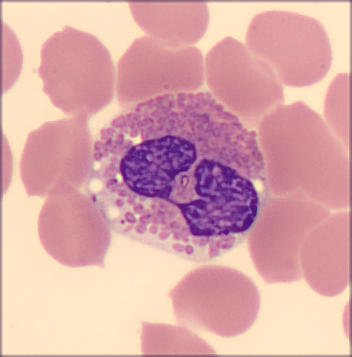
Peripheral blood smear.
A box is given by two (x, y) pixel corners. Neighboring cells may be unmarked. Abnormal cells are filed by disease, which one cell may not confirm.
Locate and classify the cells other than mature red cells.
Eosinophil: (94, 90)-(266, 266)